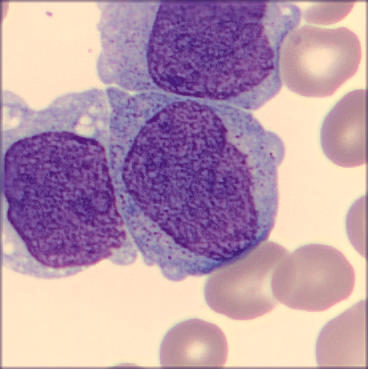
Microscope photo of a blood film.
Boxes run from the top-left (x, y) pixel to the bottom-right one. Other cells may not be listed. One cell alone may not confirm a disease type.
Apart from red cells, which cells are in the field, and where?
3 cells are marked: monoblast (3).
Monoblast: (3, 98) to (126, 283)
Monoblast: (96, 0) to (298, 112)
Monoblast: (110, 89) to (283, 283)